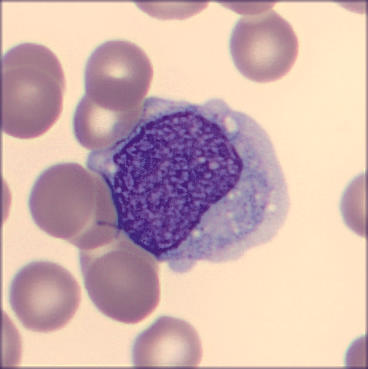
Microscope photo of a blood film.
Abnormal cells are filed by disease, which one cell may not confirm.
The cell is a monocyte.